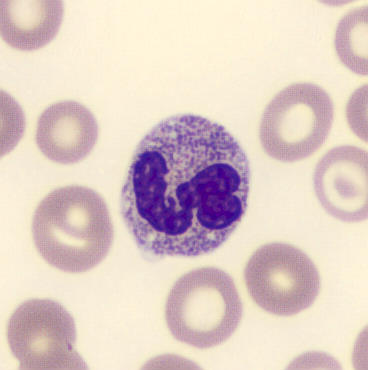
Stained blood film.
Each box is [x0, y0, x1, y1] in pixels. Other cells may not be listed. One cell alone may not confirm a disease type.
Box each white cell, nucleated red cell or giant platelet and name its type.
Neutrophil: [117, 111, 255, 262]